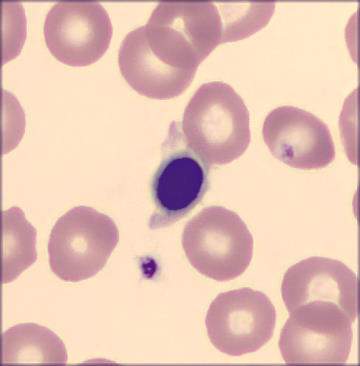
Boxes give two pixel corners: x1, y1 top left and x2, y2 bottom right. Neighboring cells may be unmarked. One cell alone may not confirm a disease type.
Microscope photo of a blood film.
x1=147 y1=153 x2=205 y2=228: erythroblast